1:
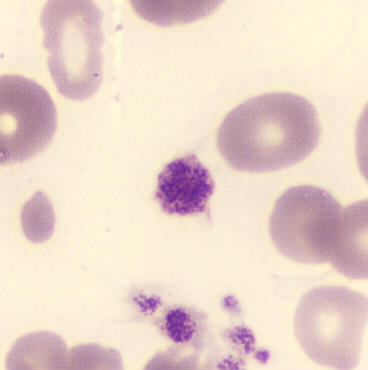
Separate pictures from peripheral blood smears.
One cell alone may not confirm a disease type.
Giant platelet.
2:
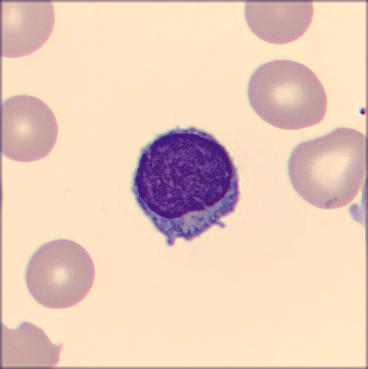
Chronic lymphocytic leukemia cell.